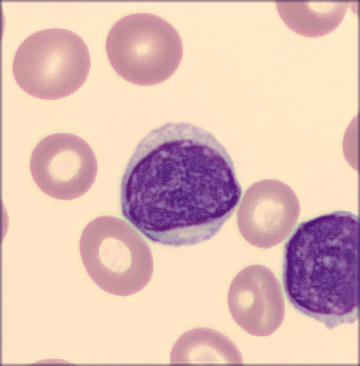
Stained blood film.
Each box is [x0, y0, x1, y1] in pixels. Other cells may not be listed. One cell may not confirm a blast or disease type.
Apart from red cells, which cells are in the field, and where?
Chronic lymphocytic leukemia cell: [118, 121, 241, 247]
Chronic lymphocytic leukemia cell: [279, 210, 359, 328]